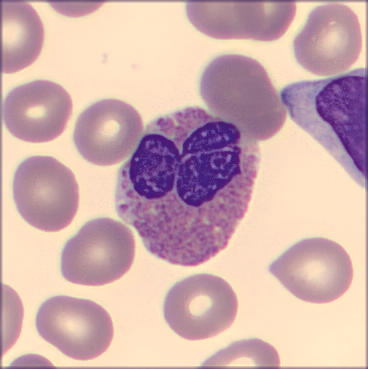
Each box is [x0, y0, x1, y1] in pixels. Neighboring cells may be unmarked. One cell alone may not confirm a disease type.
Stained blood film.
Eosinophil: [114, 106, 260, 268]